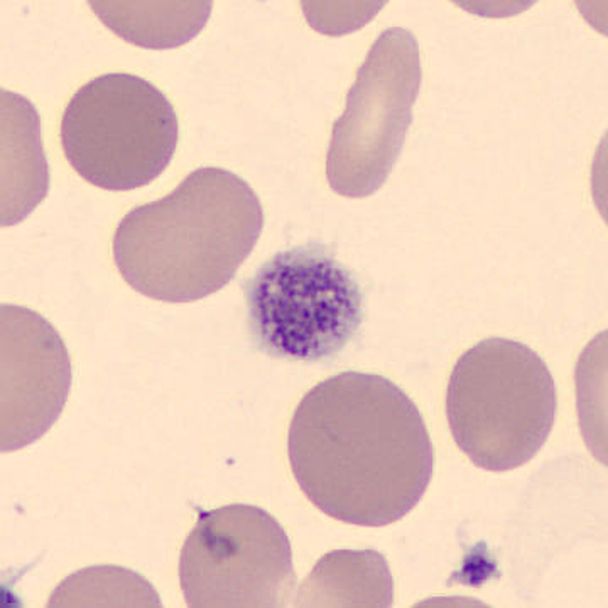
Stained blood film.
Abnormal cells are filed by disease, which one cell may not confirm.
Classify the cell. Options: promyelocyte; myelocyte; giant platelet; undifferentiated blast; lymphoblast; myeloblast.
The cell is a giant platelet.